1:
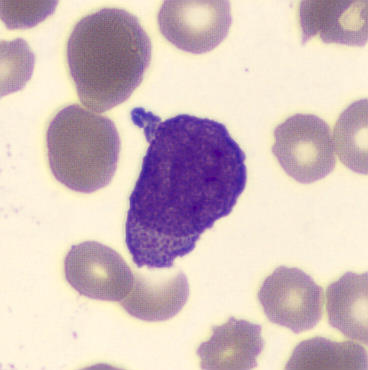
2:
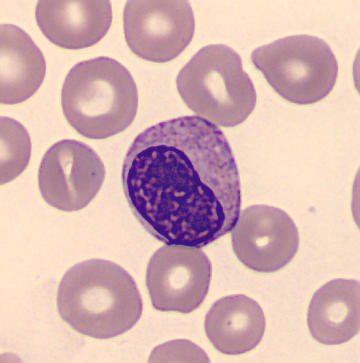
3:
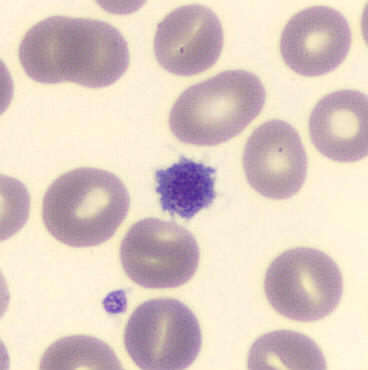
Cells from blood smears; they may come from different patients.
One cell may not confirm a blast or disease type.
1: acute promyelocytic leukemia (AML-M3) cell
2: metamyelocyte
3: giant platelet